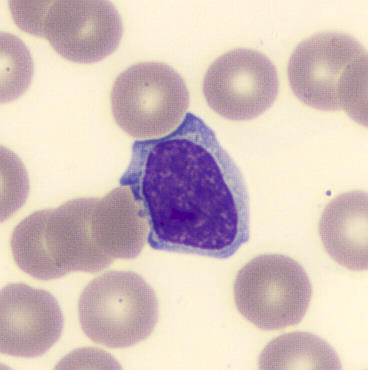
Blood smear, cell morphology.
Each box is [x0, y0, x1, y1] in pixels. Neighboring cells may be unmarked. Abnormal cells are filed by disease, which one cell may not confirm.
Hyperbasophilic/activated lymphocyte: [123, 111, 252, 260]